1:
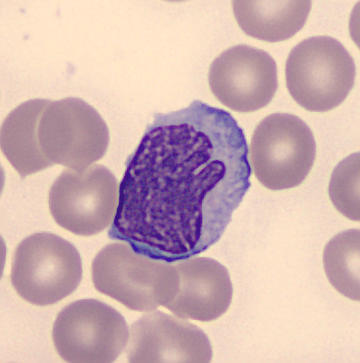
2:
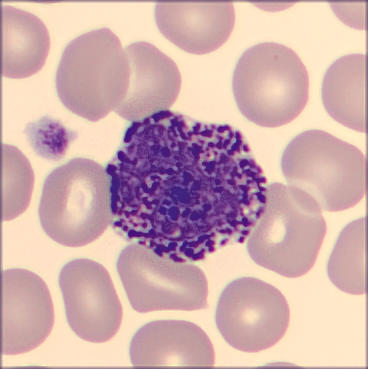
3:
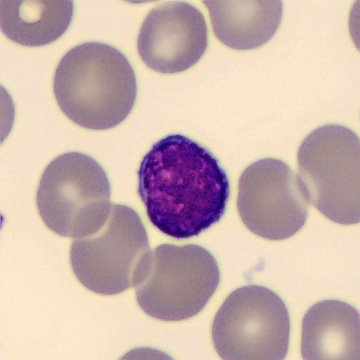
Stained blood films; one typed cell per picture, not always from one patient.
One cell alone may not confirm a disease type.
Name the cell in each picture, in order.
1: hyperbasophilic/activated lymphocyte
2: basophil
3: lymphocyte